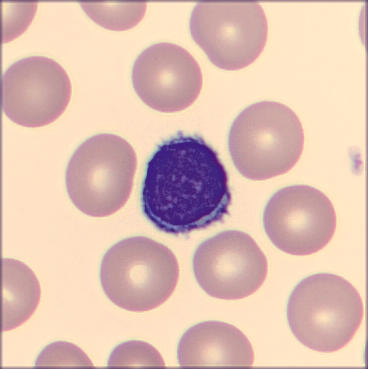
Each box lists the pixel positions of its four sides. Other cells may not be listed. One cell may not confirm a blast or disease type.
Microscope photo of a blood film.
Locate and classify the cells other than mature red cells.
Lymphocyte: left=139, top=130, right=230, bottom=236